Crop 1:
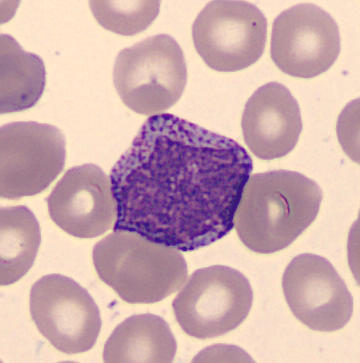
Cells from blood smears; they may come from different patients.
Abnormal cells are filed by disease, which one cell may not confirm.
Myelocyte.
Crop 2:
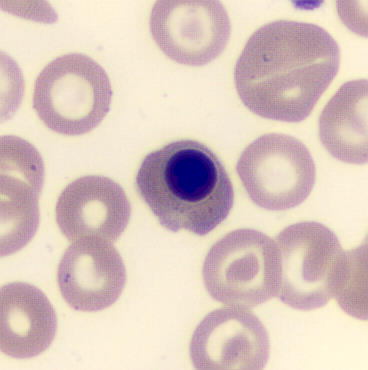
Erythroblast.
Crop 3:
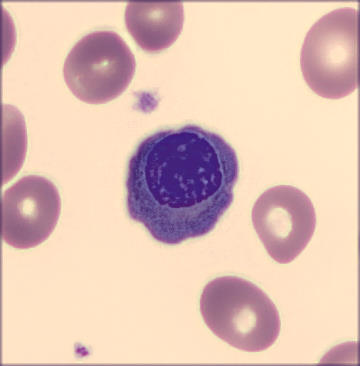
Erythroblast.
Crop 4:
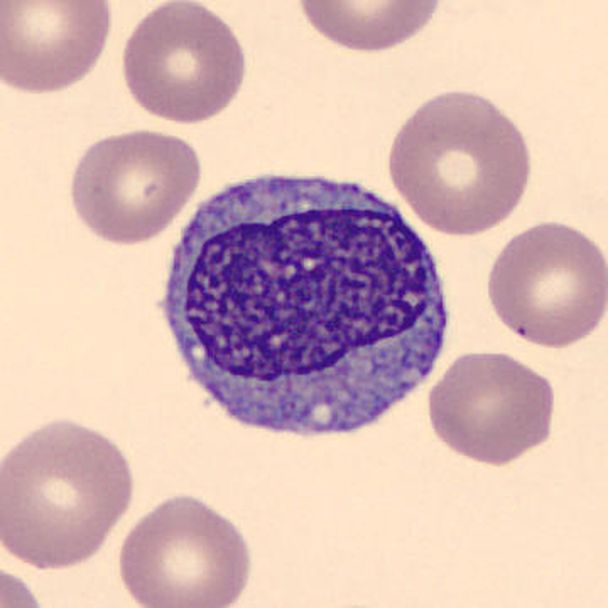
Monoblast.